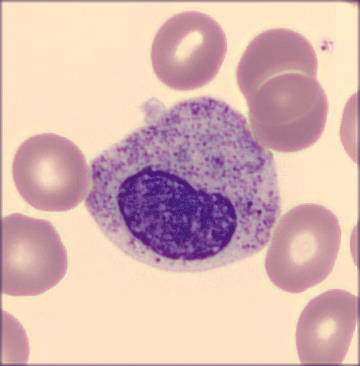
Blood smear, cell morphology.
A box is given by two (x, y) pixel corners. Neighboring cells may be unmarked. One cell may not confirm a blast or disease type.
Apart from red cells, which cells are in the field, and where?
Neutrophil: (83, 96)-(282, 276)